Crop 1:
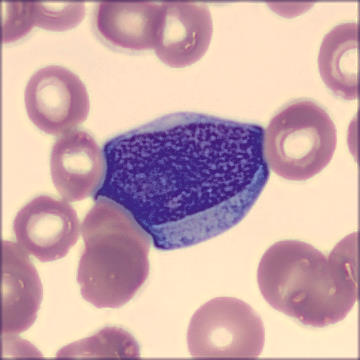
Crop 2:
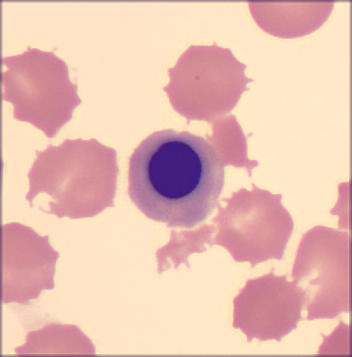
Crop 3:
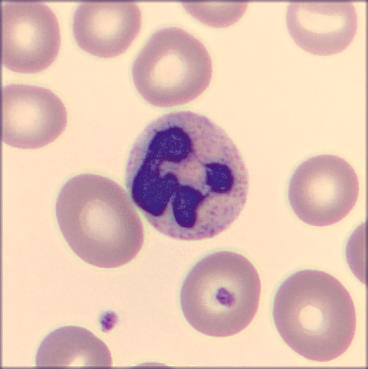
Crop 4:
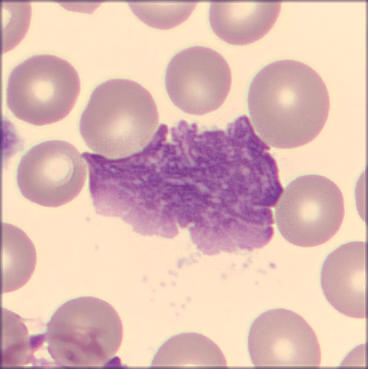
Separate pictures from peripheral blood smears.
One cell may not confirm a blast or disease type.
Crop 1: undifferentiated blast
Crop 2: erythroblast
Crop 3: neutrophil
Crop 4: lysed cell